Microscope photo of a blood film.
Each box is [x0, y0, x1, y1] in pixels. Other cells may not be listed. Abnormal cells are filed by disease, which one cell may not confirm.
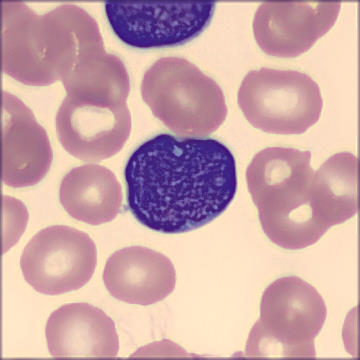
[124, 131, 238, 236]: undifferentiated blast